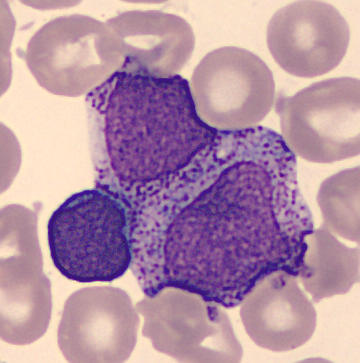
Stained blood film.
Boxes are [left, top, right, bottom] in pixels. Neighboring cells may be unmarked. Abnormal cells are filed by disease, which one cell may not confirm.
[73, 67, 203, 176]: myelocyte
[126, 113, 346, 363]: promyelocyte